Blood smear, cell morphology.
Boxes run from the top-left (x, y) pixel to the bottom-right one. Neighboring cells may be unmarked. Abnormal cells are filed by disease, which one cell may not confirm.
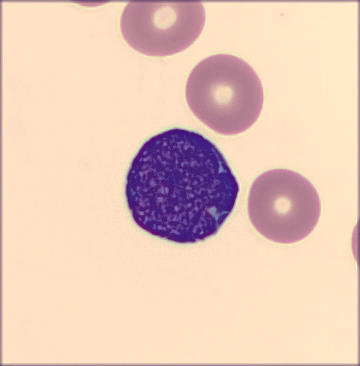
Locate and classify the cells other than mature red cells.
Lymphoblast: (123, 126) to (239, 246)